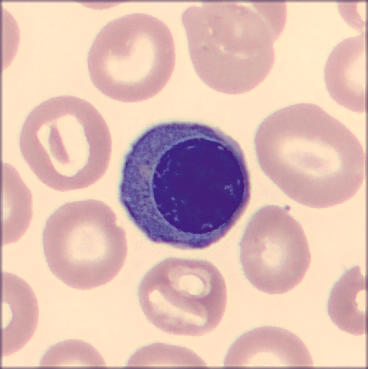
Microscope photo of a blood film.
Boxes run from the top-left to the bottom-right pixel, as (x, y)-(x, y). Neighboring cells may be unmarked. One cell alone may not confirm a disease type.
(117, 115)-(250, 252): erythroblast